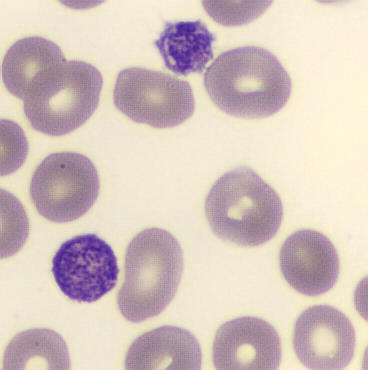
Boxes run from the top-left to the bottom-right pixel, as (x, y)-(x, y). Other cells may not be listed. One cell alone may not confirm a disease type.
Microscope photo of a blood film.
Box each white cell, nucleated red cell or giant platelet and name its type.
Giant platelet: (51, 230)-(120, 302)
Giant platelet: (141, 2)-(211, 87)